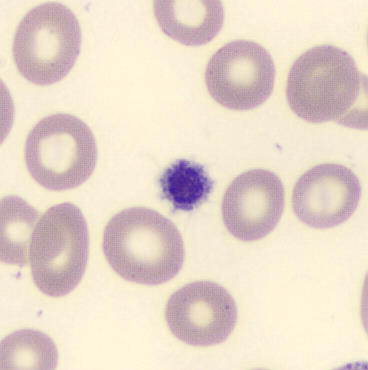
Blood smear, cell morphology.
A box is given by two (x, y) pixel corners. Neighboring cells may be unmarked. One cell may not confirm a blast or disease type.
Giant platelet: (146, 145)-(211, 220)